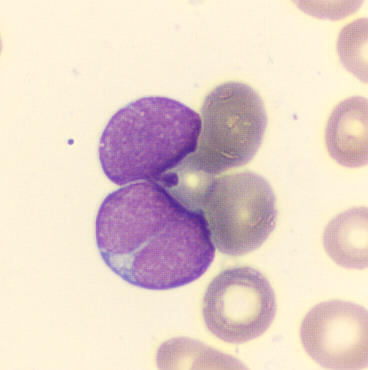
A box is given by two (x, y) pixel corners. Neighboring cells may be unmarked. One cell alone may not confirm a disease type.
Blood smear, cell morphology.
Lymphoblast: (92, 178)-(216, 293)
Lymphoblast: (94, 93)-(203, 184)